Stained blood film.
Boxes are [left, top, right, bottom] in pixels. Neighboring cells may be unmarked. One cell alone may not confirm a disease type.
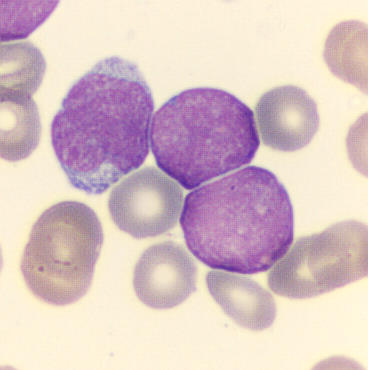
3 cells are marked: lymphoblast (3).
Lymphoblast: [37, 48, 148, 173]
Lymphoblast: [150, 82, 262, 190]
Lymphoblast: [177, 161, 279, 252]